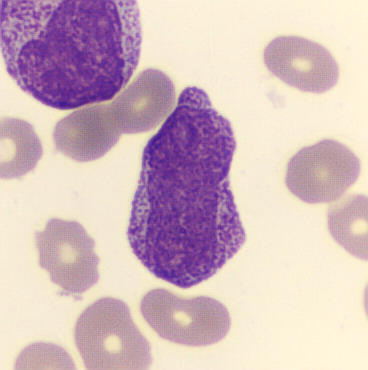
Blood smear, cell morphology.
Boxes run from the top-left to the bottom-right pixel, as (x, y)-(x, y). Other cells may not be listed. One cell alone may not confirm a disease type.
(126, 84)-(246, 292): acute promyelocytic leukemia (AML-M3) cell